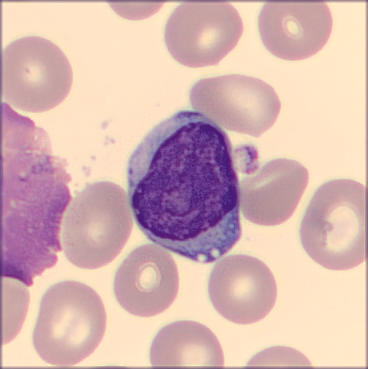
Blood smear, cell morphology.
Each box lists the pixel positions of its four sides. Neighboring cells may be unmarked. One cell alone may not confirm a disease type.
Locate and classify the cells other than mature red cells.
Lysed cell: left=0, top=89, right=77, bottom=292
Chronic lymphocytic leukemia cell: left=125, top=108, right=242, bottom=264